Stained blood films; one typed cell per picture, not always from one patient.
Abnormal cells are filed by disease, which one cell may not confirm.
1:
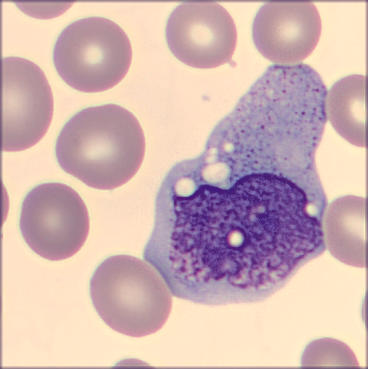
Monocyte.
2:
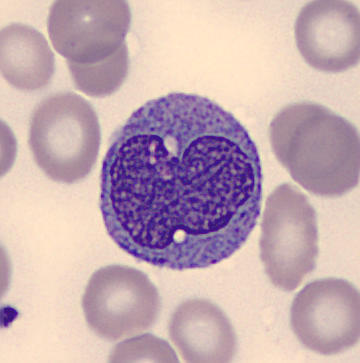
Monoblast.
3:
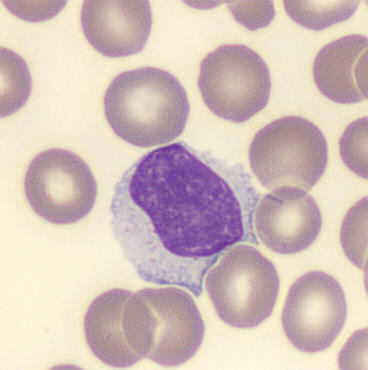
Large granular lymphocyte.